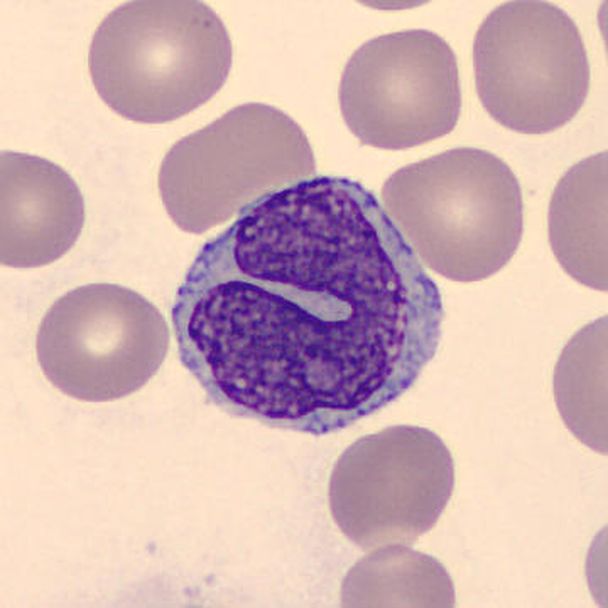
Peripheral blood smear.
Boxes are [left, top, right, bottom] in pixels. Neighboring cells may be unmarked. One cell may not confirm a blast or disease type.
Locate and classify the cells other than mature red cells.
Monocyte: [171, 174, 444, 439]